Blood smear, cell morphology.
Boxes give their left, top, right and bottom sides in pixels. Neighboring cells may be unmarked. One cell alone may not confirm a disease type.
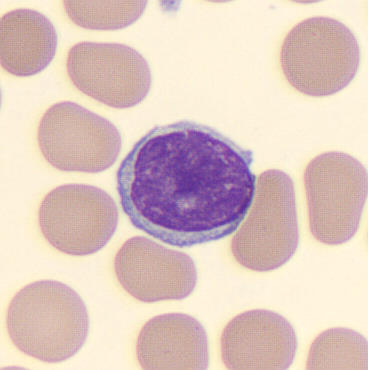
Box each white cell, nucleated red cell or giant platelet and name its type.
Mantle cell lymphoma cell: left=115, top=117, right=257, bottom=249